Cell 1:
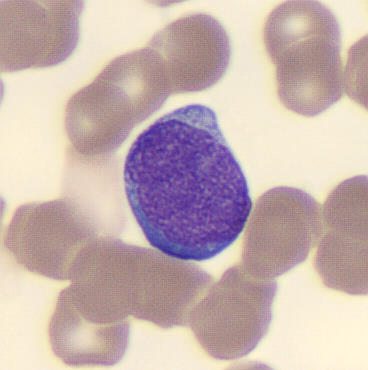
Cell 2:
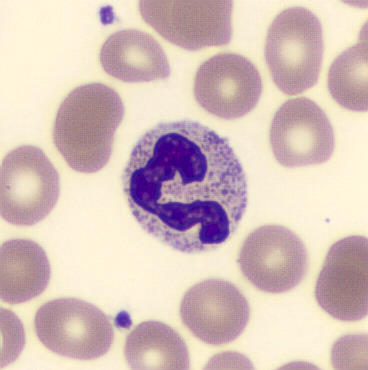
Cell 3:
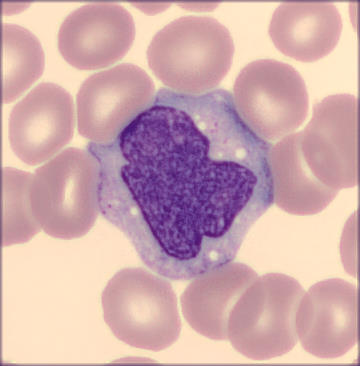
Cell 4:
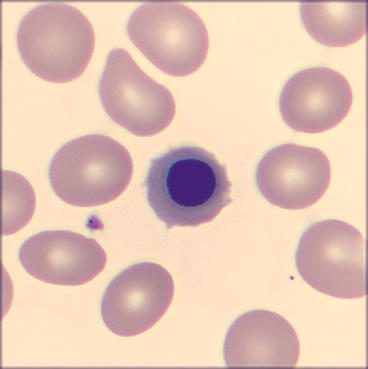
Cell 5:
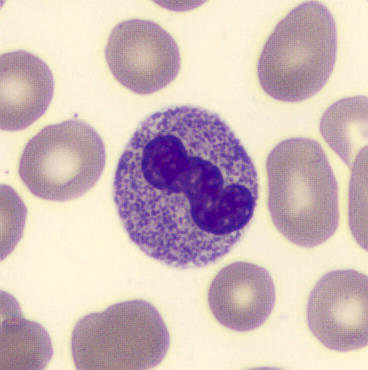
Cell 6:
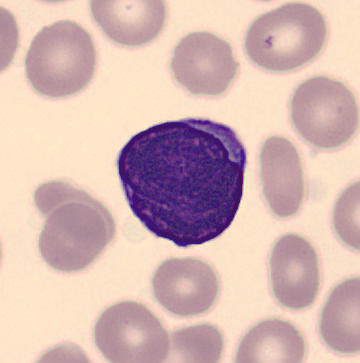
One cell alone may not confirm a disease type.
Cells from blood smears; they may come from different patients.
Cell 1: undifferentiated blast
Cell 2: neutrophil
Cell 3: monocyte
Cell 4: erythroblast
Cell 5: neutrophil
Cell 6: Sézary cell